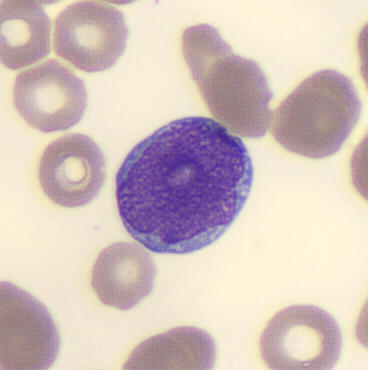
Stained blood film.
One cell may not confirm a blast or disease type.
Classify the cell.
Undifferentiated blast.